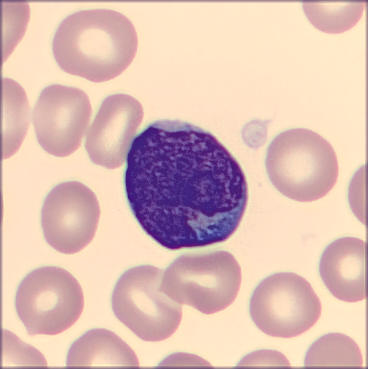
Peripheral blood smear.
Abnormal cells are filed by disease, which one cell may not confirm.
Lymphoblast.